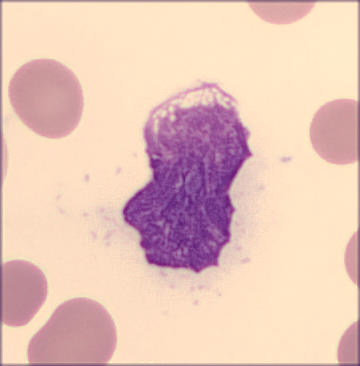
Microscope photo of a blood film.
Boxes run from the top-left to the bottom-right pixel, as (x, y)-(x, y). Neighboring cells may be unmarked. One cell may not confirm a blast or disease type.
(131, 76)-(253, 255): lysed cell